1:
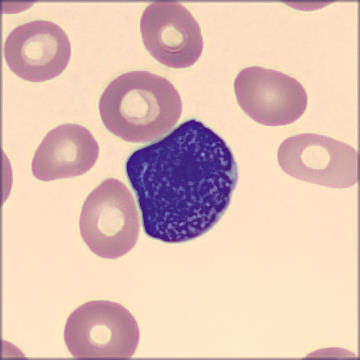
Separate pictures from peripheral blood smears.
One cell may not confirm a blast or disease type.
Undifferentiated blast.
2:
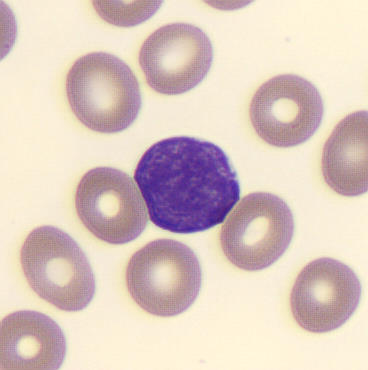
Lymphocyte.
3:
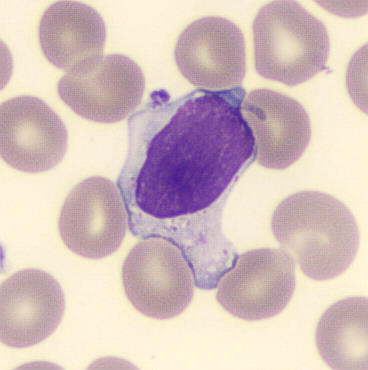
Large granular lymphocyte.
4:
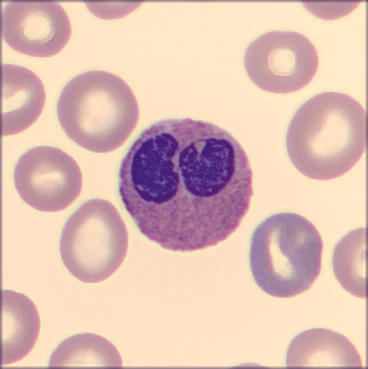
Eosinophil.
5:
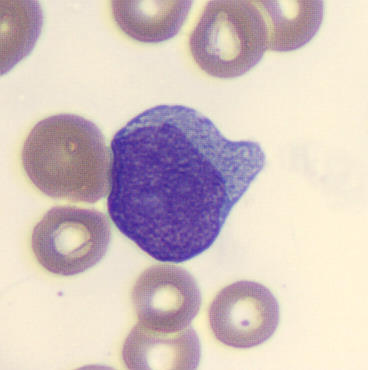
Myeloblast.
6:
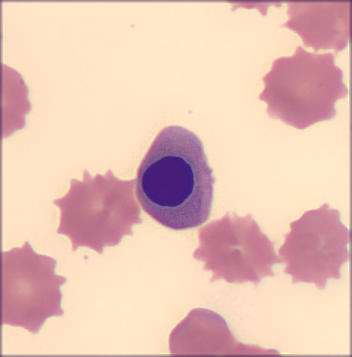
Erythroblast.